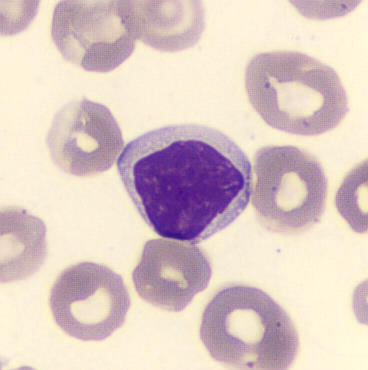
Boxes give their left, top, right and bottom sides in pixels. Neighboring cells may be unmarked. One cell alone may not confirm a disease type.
Blood smear, cell morphology.
left=118, top=119, right=254, bottom=243: lymphocyte